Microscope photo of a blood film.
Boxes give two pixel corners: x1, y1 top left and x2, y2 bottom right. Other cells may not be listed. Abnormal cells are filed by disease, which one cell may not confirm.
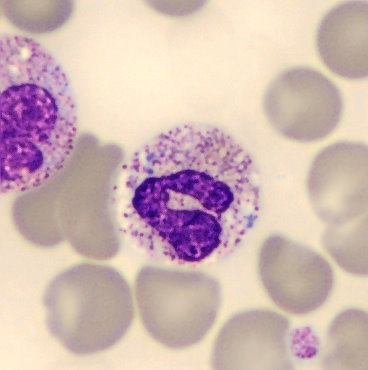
x1=0 y1=32 x2=82 y2=197: neutrophil
x1=117 y1=119 x2=261 y2=269: neutrophil